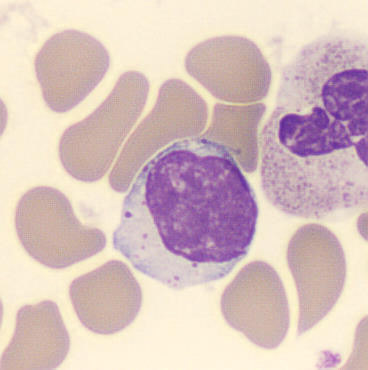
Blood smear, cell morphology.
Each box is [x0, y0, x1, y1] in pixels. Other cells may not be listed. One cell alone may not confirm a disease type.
[111, 136, 260, 290]: large granular lymphocyte